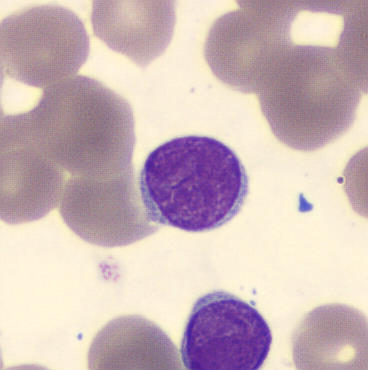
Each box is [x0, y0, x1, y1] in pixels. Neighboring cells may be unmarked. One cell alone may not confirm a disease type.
Stained blood film.
Sézary cell: [139, 132, 249, 233]